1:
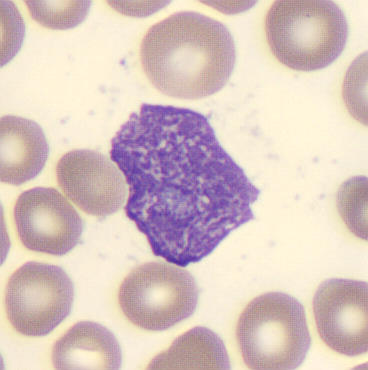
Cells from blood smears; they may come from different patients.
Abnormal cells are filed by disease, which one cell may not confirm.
Lysed cell.
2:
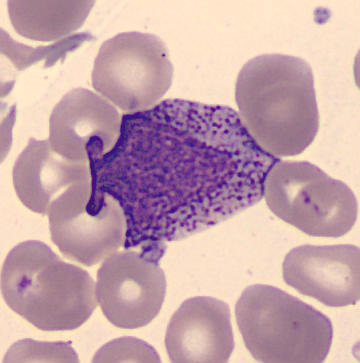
Promyelocyte.
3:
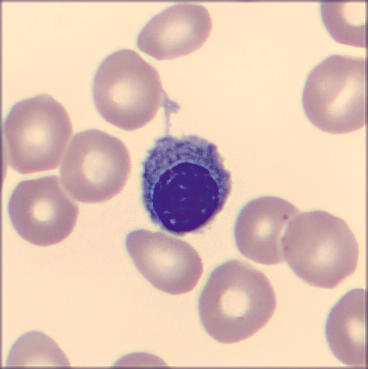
Erythroblast.